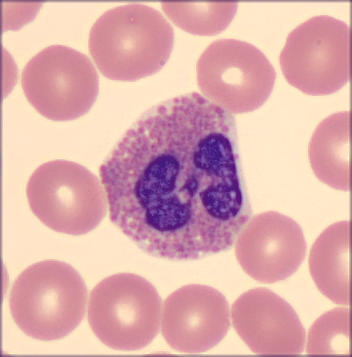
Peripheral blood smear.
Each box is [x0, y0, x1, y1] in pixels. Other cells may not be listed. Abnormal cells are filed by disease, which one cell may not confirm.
Eosinophil: [98, 92, 250, 263]